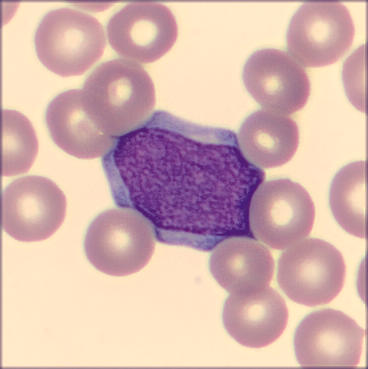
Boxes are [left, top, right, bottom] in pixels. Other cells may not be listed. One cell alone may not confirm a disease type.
Stained blood film.
Myeloblast: [101, 107, 263, 251]